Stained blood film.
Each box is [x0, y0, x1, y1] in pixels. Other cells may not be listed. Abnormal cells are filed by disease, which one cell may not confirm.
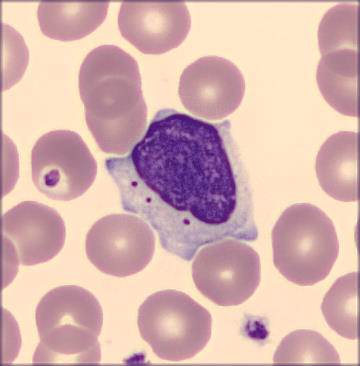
[107, 108, 255, 261]: large granular lymphocyte